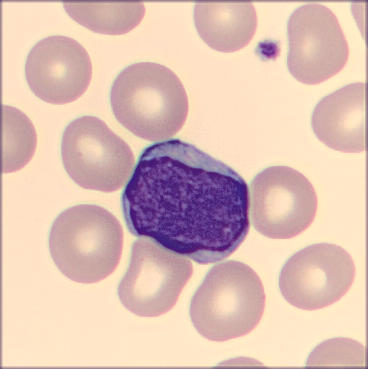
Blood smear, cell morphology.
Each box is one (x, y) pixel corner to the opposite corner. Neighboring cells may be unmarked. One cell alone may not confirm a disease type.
(122, 136) to (250, 264): chronic lymphocytic leukemia cell